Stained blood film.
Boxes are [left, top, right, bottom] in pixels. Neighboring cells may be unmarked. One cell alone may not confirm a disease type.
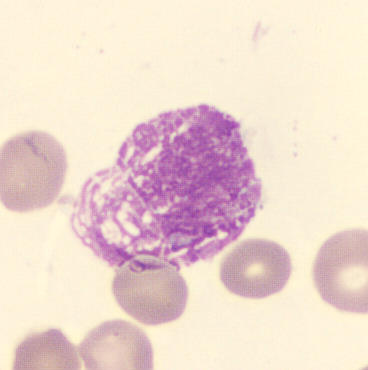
Lysed cell: [73, 100, 262, 274]